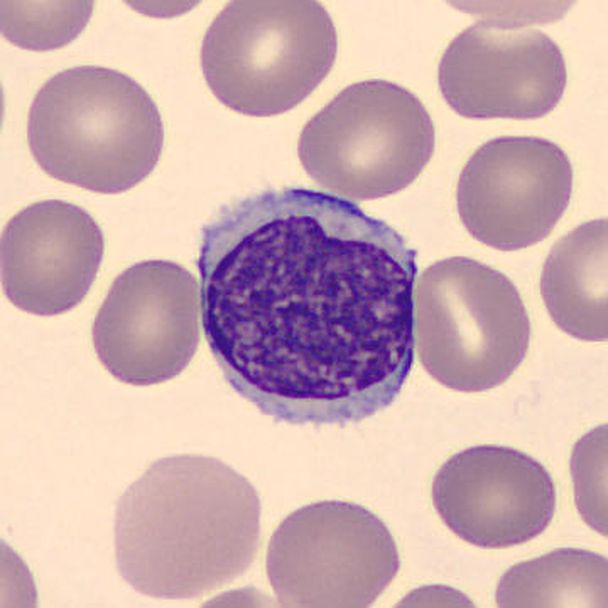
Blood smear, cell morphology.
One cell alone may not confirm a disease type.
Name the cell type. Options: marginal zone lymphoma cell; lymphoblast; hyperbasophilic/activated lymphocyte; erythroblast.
The cell is a marginal zone lymphoma cell.